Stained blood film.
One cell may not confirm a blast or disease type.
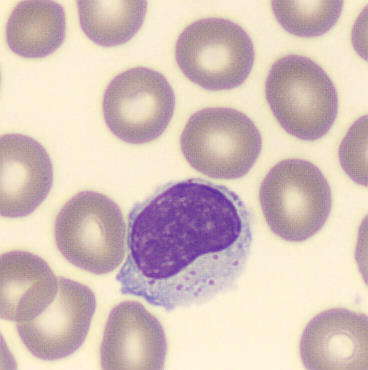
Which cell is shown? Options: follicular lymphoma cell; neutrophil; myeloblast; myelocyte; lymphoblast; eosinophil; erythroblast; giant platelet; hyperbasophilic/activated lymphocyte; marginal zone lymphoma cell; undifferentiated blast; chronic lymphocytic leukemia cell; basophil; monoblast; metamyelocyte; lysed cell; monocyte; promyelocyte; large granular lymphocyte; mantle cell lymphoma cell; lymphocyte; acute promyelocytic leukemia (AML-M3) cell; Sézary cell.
The cell is a large granular lymphocyte.